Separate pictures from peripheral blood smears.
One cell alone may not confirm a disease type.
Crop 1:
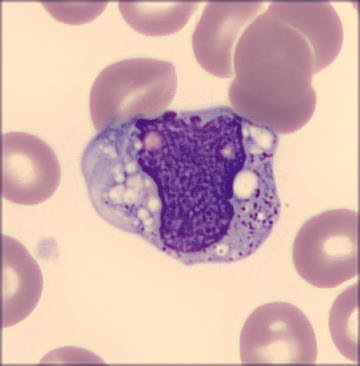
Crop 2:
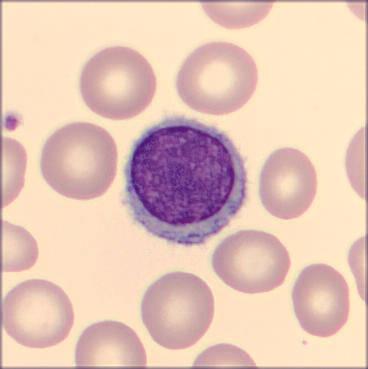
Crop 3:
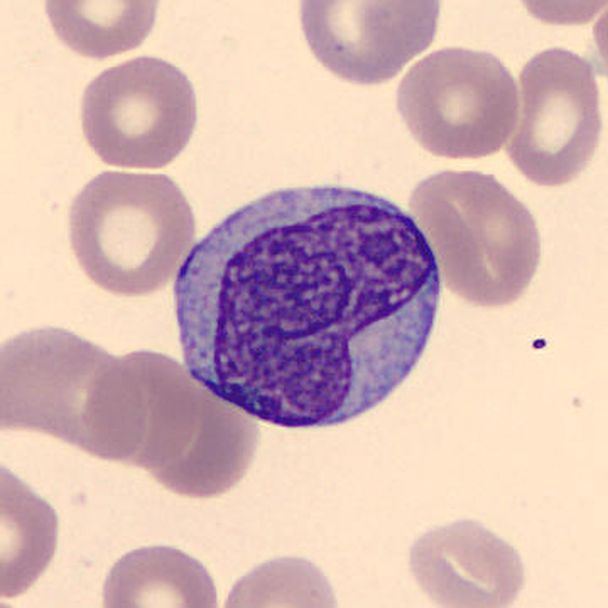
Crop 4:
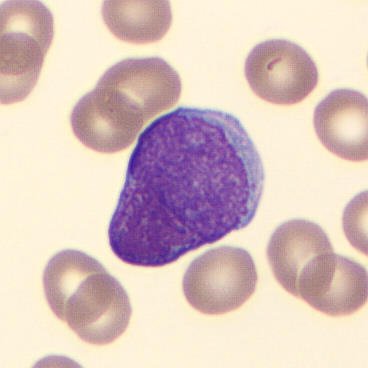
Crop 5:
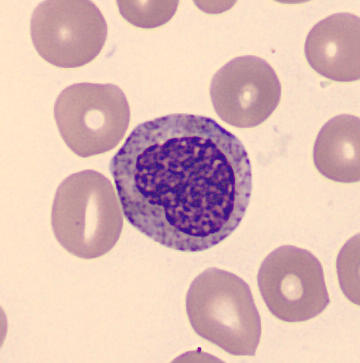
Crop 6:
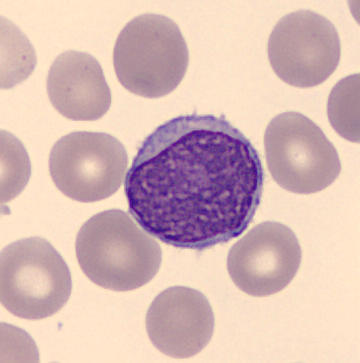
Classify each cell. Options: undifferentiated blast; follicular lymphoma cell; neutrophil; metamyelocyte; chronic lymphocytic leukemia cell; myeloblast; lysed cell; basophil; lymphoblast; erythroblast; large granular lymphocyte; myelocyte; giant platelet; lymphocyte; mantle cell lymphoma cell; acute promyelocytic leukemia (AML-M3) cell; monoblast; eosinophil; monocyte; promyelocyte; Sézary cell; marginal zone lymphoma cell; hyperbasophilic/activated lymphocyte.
Crop 1: monocyte
Crop 2: marginal zone lymphoma cell
Crop 3: monoblast
Crop 4: acute promyelocytic leukemia (AML-M3) cell
Crop 5: myelocyte
Crop 6: mantle cell lymphoma cell